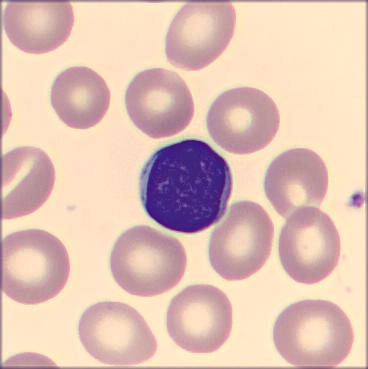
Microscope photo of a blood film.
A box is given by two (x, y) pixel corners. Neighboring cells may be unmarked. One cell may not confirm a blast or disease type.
(138, 135)-(233, 233): chronic lymphocytic leukemia cell